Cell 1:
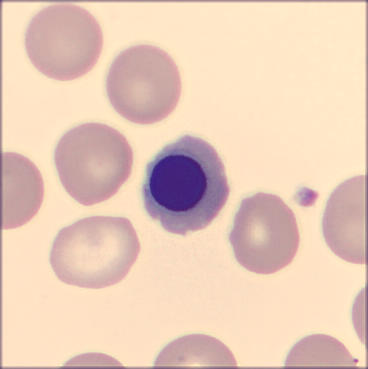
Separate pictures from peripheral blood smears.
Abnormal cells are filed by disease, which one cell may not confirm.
Erythroblast.
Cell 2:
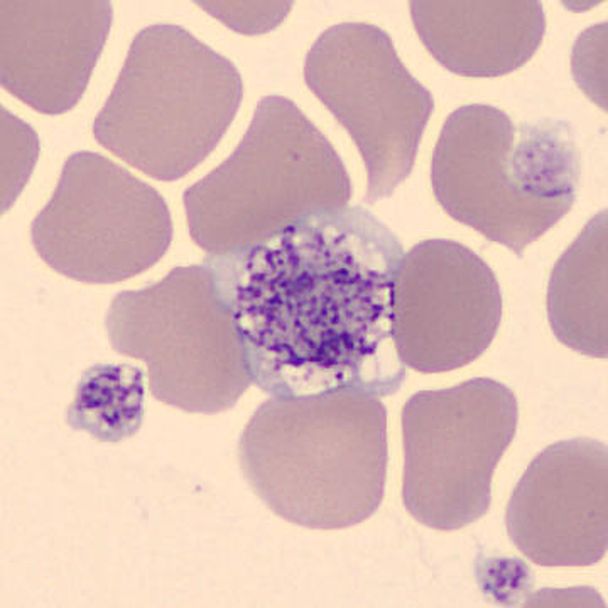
Giant platelet.
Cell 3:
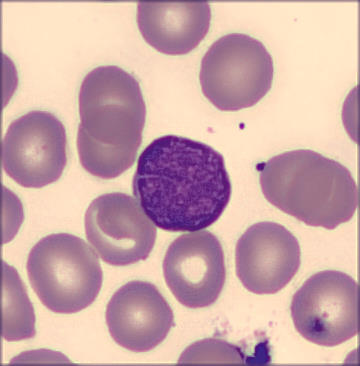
Follicular lymphoma cell.